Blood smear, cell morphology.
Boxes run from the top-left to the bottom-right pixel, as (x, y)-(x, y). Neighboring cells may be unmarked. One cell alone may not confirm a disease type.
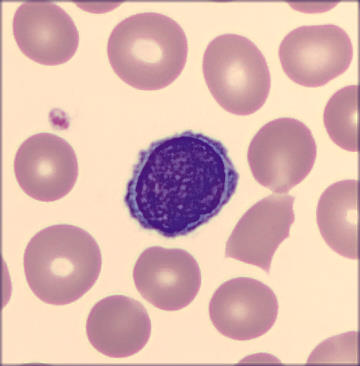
(123, 128)-(238, 238): lymphocyte